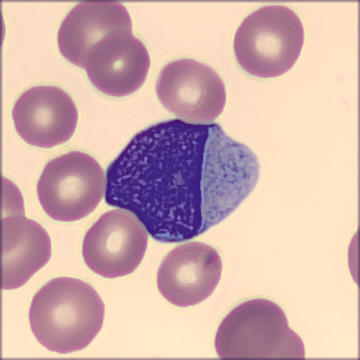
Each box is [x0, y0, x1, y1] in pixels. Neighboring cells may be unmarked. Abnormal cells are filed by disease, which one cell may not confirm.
Peripheral blood smear.
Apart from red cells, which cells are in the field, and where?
Myeloblast: [103, 115, 259, 244]